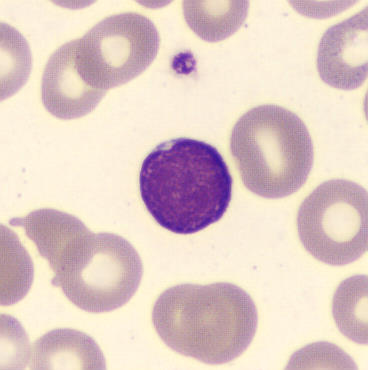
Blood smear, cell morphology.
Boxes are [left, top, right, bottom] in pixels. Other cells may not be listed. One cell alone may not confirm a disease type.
Lymphocyte: [137, 134, 233, 235]